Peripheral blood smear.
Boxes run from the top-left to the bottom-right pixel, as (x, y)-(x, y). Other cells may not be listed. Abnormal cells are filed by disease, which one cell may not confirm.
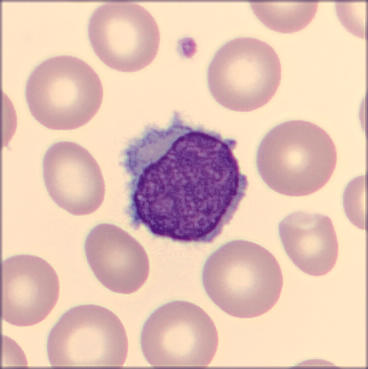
Marginal zone lymphoma cell: (121, 116)-(246, 244)